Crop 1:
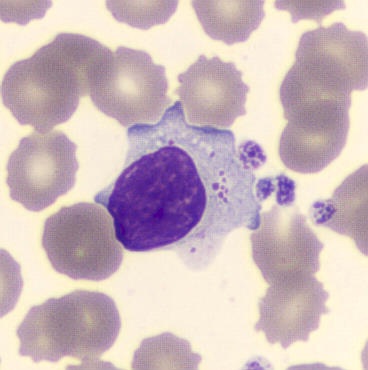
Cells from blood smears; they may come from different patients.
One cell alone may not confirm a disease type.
Large granular lymphocyte.
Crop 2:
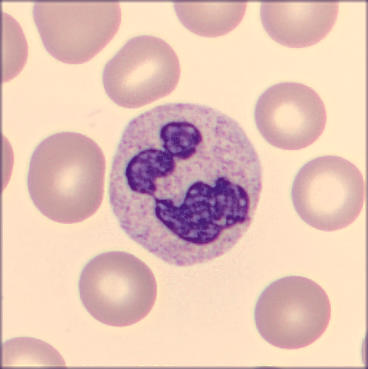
Neutrophil.
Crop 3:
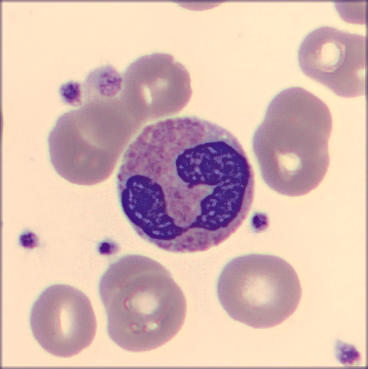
Eosinophil.